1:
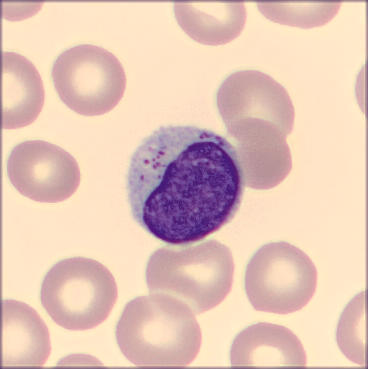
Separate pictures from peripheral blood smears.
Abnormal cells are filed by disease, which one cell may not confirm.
Large granular lymphocyte.
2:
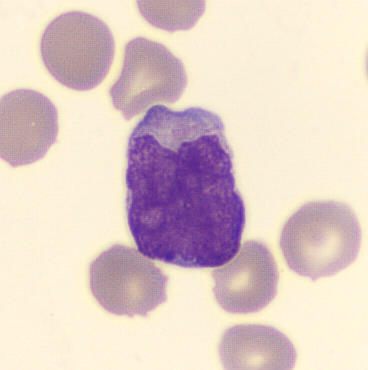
Acute promyelocytic leukemia (AML-M3) cell.